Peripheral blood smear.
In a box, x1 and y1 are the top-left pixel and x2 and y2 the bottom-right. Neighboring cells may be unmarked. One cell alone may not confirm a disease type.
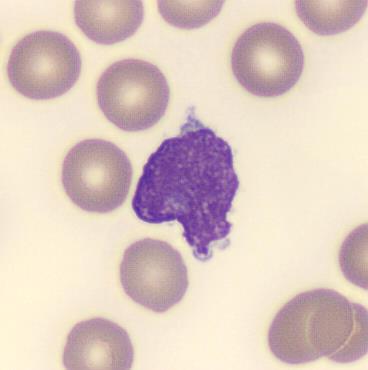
Undifferentiated blast: x1=131 y1=112 x2=242 y2=262